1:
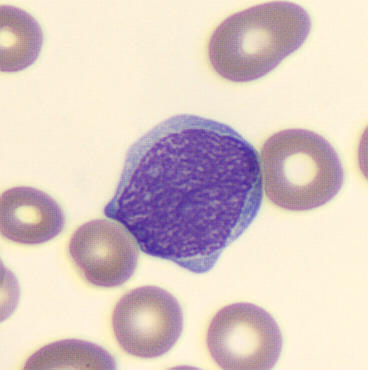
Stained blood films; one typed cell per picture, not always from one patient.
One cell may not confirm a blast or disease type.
Mantle cell lymphoma cell.
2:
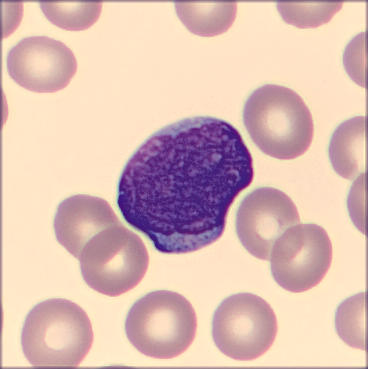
Lymphoblast.
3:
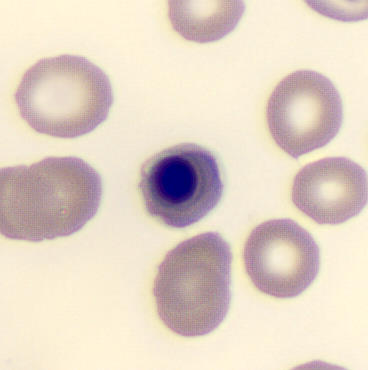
Erythroblast.